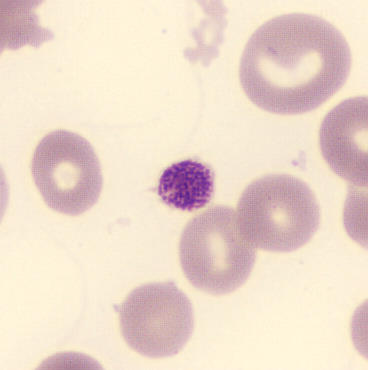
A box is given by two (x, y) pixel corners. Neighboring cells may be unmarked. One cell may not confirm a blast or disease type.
Microscope photo of a blood film.
(145, 149)-(230, 224): giant platelet